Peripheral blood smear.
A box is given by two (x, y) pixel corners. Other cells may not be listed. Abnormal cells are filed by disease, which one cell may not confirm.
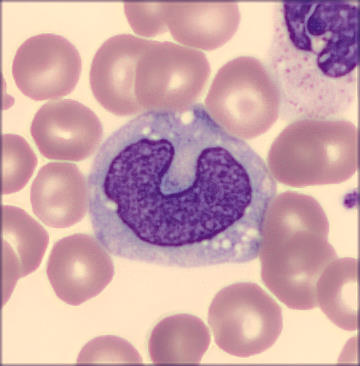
Monocyte: (85, 104)-(270, 271)
Neutrophil: (257, 0)-(359, 134)